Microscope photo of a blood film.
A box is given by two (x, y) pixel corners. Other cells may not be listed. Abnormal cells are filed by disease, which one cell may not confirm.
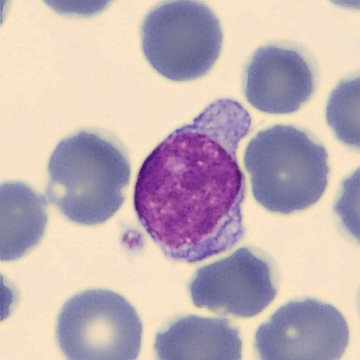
Chronic lymphocytic leukemia cell: (132, 100)-(251, 265)